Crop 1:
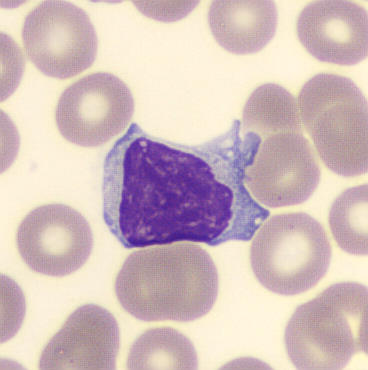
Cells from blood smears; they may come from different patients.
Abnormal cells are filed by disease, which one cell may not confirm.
Hyperbasophilic/activated lymphocyte.
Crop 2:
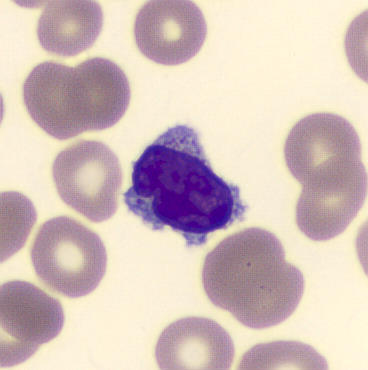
Lymphocyte.
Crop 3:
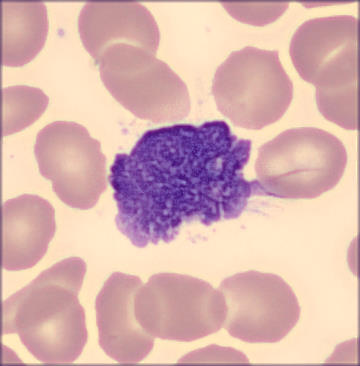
Lysed cell.
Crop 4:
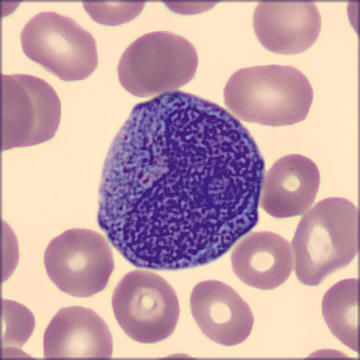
Acute promyelocytic leukemia (AML-M3) cell.
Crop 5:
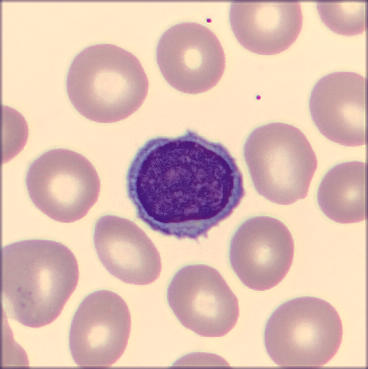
Chronic lymphocytic leukemia cell.
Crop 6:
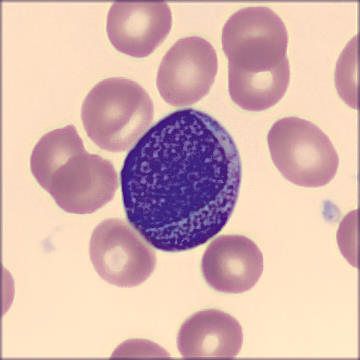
Acute promyelocytic leukemia (AML-M3) cell.